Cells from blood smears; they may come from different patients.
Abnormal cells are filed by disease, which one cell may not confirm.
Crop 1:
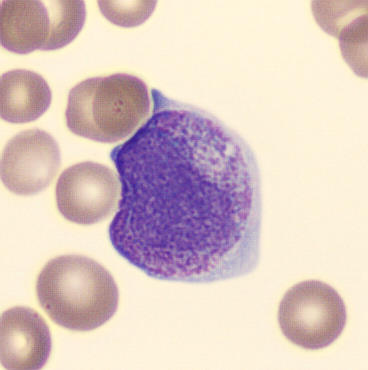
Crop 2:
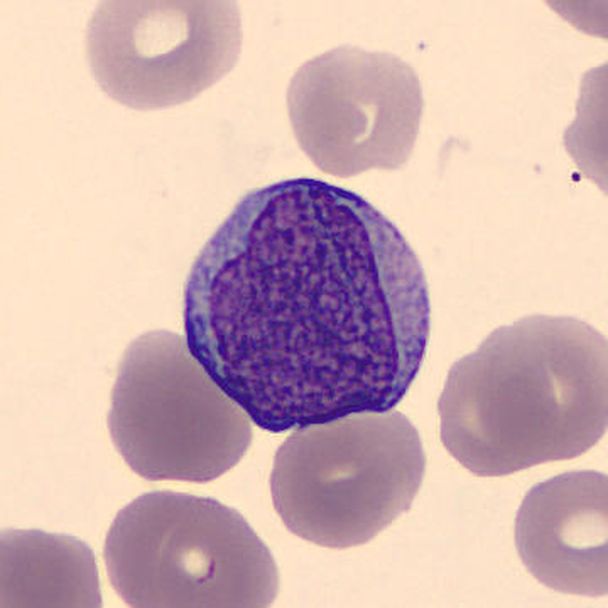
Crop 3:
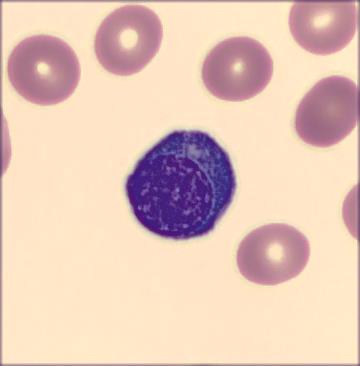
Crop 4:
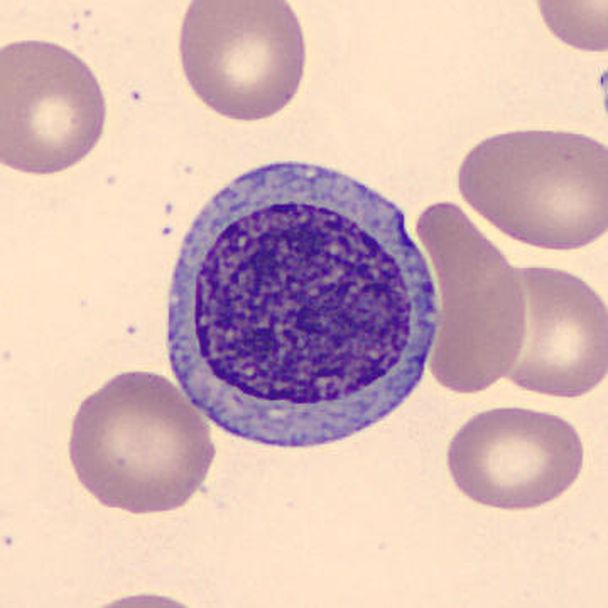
Crop 1: acute promyelocytic leukemia (AML-M3) cell
Crop 2: myeloblast
Crop 3: erythroblast
Crop 4: monoblast